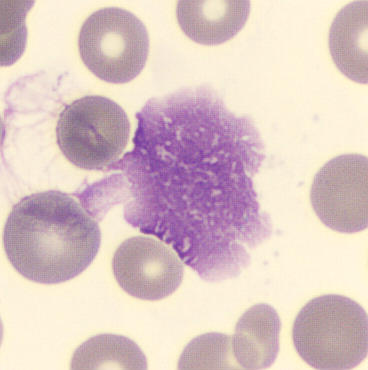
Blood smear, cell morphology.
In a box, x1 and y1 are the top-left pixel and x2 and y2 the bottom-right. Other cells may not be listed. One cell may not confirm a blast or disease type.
Lysed cell: x1=122 y1=87 x2=269 y2=284